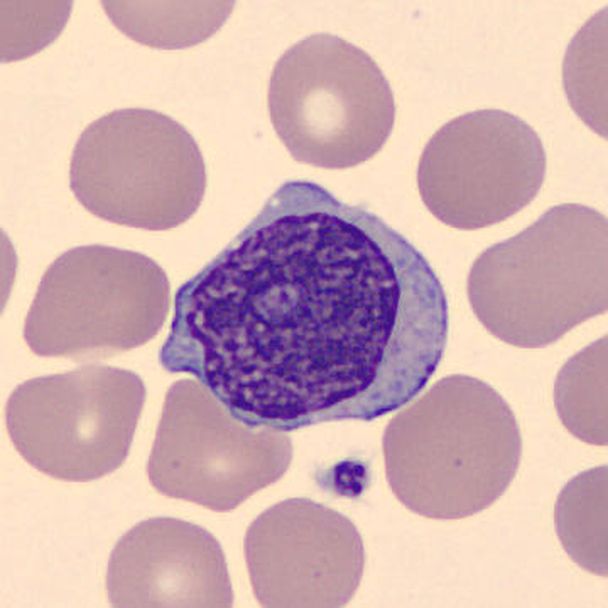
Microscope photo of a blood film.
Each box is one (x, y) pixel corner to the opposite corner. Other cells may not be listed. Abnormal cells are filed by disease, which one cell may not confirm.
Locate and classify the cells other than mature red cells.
Hyperbasophilic/activated lymphocyte: (176, 173) to (463, 425)